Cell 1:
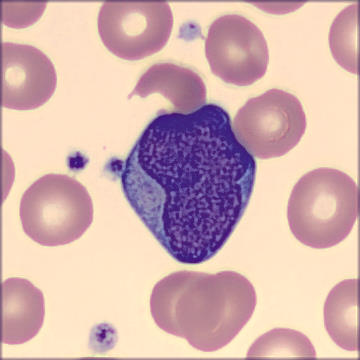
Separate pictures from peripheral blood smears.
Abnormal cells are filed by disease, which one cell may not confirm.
Myeloblast.
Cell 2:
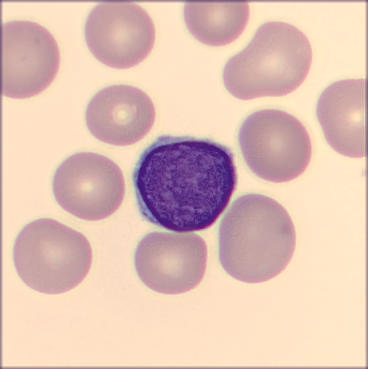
Follicular lymphoma cell.
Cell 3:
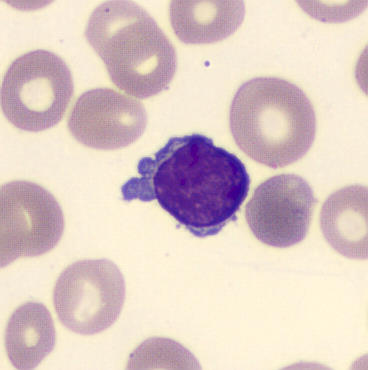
Lymphocyte.
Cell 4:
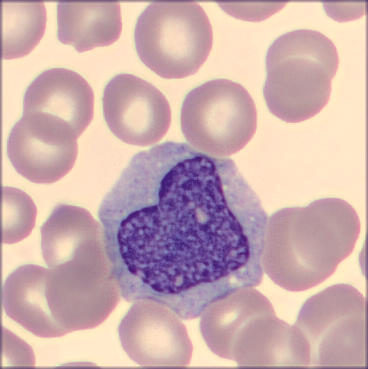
Monocyte.